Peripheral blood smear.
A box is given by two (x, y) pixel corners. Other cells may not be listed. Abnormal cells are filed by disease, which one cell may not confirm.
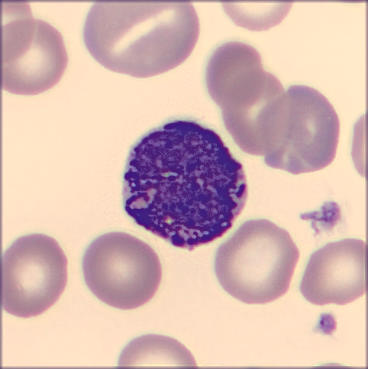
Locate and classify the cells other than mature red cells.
Basophil: (121, 115)-(246, 250)